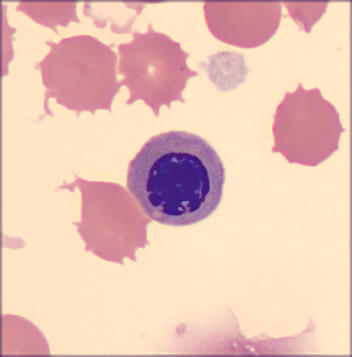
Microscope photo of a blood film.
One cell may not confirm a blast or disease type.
The cell is an erythroblast.